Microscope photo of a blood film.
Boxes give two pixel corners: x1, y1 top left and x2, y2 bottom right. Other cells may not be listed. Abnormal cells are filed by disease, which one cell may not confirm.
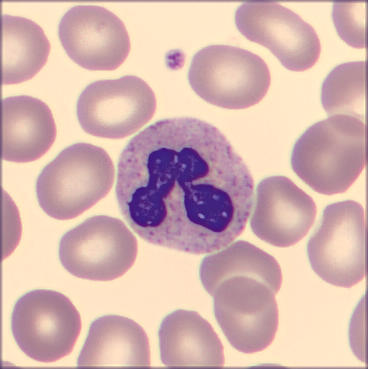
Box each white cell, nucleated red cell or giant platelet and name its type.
Neutrophil: x1=114 y1=116 x2=255 y2=257